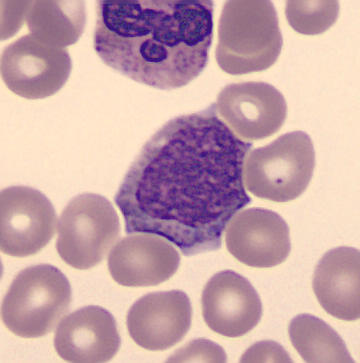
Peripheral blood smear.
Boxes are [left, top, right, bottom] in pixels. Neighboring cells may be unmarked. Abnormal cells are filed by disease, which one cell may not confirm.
Myelocyte: [113, 108, 253, 255]